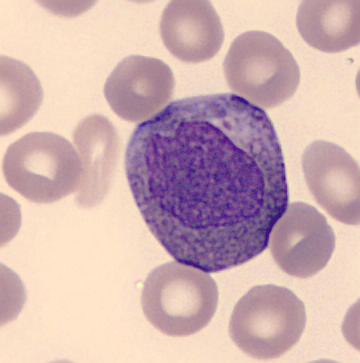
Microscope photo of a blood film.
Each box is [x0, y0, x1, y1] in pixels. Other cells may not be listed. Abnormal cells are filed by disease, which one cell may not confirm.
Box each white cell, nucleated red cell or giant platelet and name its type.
Promyelocyte: [121, 92, 288, 275]